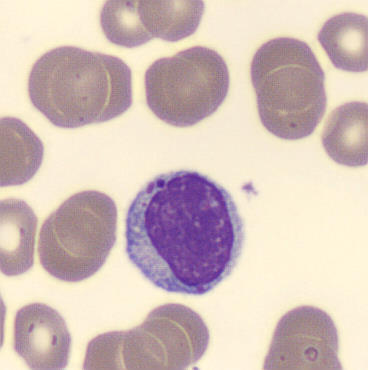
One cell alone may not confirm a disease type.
Peripheral blood smear.
Classified as a large granular lymphocyte.